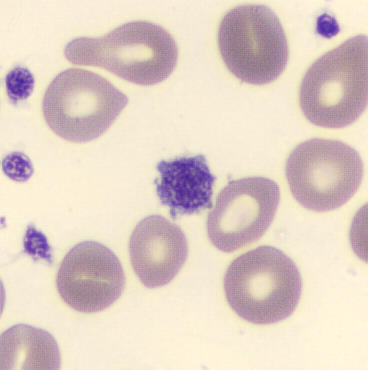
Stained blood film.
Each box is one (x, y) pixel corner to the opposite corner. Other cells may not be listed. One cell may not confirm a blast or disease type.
Giant platelet: (141, 142) to (221, 212)